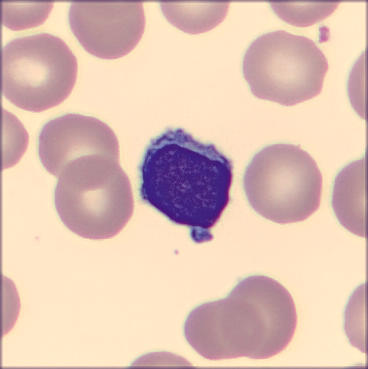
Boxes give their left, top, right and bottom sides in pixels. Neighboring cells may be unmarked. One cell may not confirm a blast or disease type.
Microscope photo of a blood film.
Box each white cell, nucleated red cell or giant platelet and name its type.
Lymphocyte: left=136, top=126, right=233, bottom=229